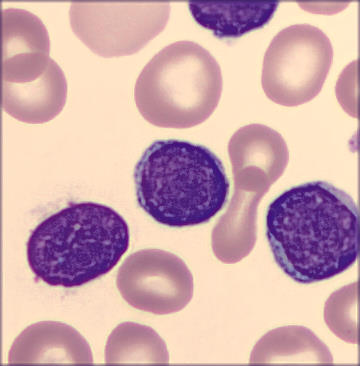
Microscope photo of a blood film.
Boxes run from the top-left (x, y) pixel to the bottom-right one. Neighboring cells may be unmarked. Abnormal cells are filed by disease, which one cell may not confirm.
3 cells are marked: chronic lymphocytic leukemia cell (3).
(24, 198) to (129, 288): chronic lymphocytic leukemia cell
(131, 136) to (228, 228): chronic lymphocytic leukemia cell
(264, 178) to (358, 284): chronic lymphocytic leukemia cell